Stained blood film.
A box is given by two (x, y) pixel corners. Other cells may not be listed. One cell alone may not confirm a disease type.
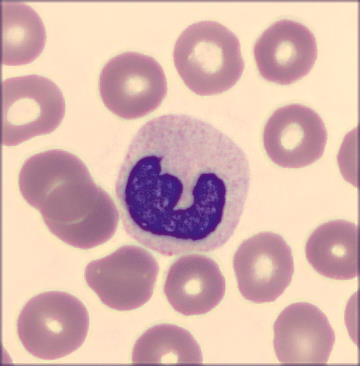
Neutrophil: (115, 114)-(252, 258)